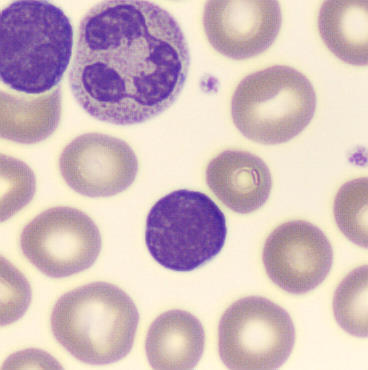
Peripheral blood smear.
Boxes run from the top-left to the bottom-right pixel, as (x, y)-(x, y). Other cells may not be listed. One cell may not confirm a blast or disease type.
(51, 5)-(199, 124): neutrophil
(140, 187)-(229, 273): follicular lymphoma cell